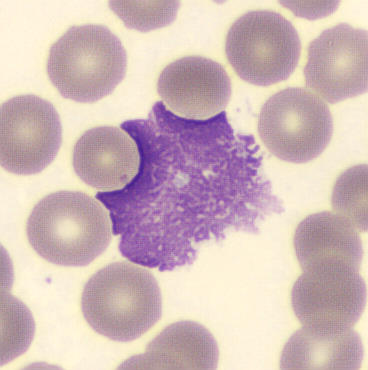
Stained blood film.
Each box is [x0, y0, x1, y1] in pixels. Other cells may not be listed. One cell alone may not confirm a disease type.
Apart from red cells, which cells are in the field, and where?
Lysed cell: [95, 101, 282, 274]